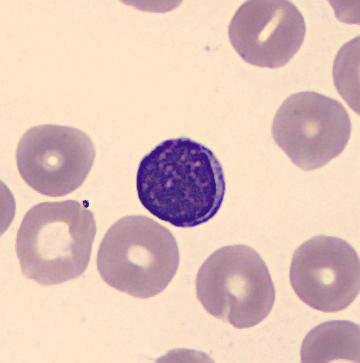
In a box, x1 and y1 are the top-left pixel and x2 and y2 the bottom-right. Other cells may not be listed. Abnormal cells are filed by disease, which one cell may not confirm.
Stained blood film.
Chronic lymphocytic leukemia cell: x1=133 y1=135 x2=228 y2=229